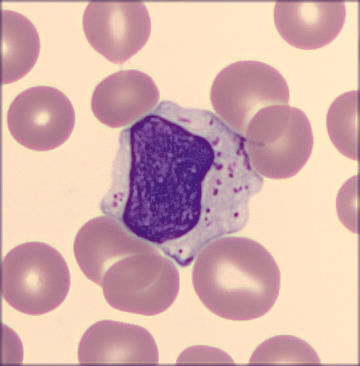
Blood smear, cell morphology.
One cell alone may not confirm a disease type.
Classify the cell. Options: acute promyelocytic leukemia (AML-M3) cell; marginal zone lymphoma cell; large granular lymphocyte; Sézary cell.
Large granular lymphocyte.